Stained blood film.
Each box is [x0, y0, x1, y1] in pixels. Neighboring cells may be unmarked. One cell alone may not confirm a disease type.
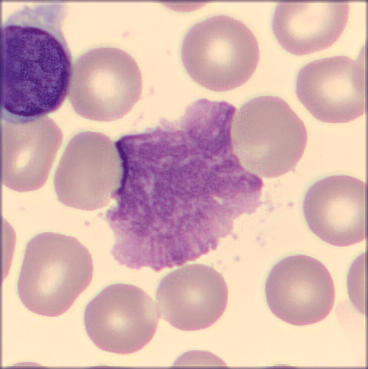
Lysed cell: [104, 106, 260, 274]